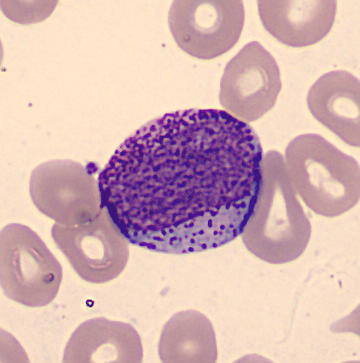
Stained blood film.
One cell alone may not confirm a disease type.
Promyelocyte.